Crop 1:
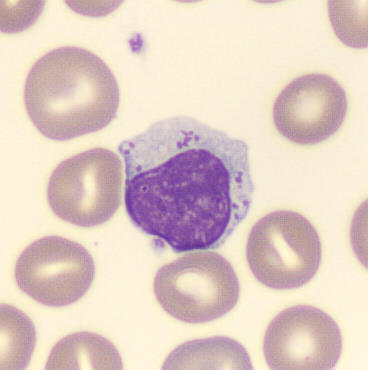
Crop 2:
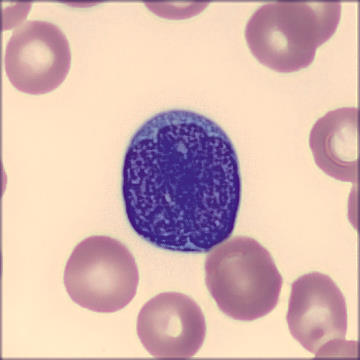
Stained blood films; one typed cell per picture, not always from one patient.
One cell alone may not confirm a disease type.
Crop 1: large granular lymphocyte
Crop 2: undifferentiated blast